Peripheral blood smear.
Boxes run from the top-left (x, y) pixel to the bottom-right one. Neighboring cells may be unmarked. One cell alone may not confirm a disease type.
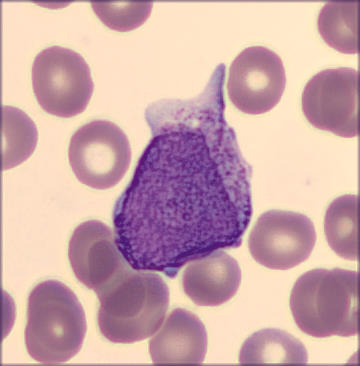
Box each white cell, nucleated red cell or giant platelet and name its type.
Myeloblast: (111, 82) to (253, 279)